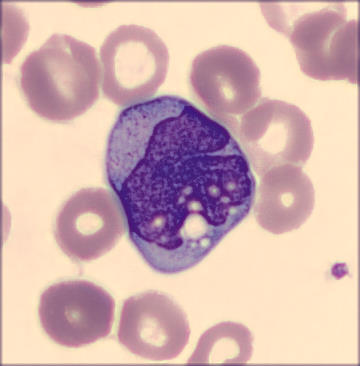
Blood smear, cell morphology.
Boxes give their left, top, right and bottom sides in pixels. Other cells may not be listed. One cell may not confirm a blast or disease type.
Monocyte: left=100, top=95, right=257, bottom=275